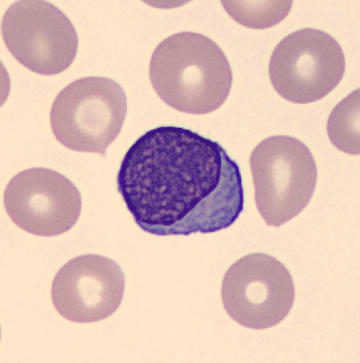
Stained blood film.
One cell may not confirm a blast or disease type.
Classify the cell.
This is a lymphocyte.